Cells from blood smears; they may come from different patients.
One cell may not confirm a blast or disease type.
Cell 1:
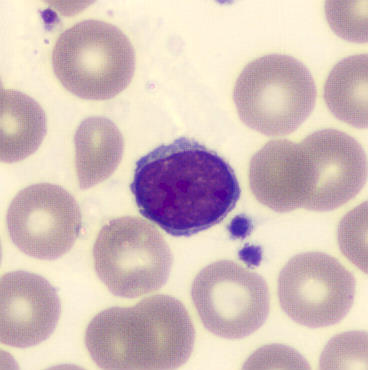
Lymphocyte.
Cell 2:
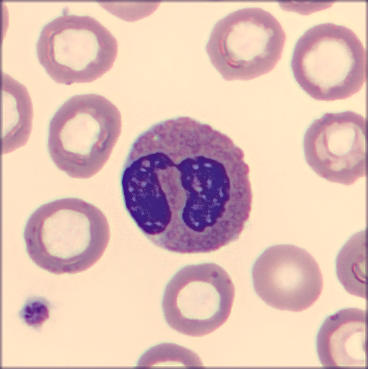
Eosinophil.
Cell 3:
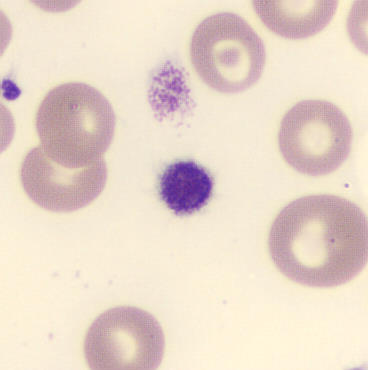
Giant platelet.
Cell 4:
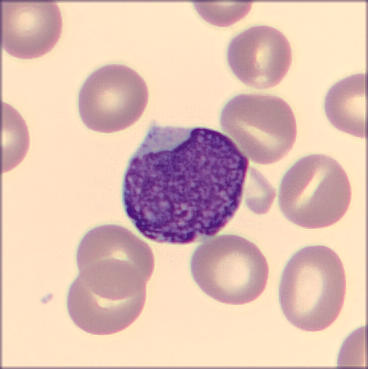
Lymphoblast.
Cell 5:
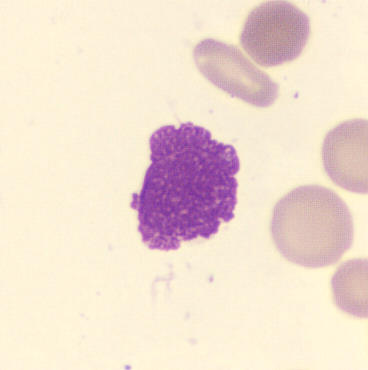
Lysed cell.
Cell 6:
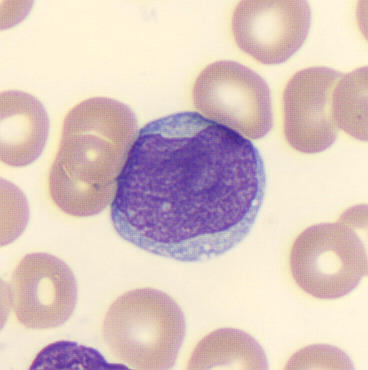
Lymphoblast.
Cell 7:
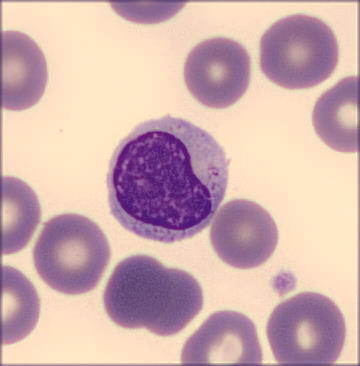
Large granular lymphocyte.
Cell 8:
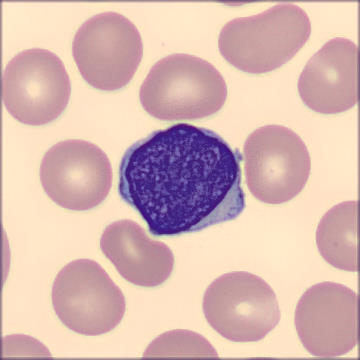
Sézary cell.